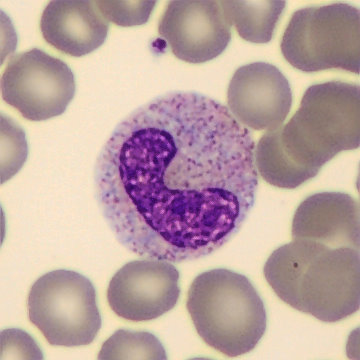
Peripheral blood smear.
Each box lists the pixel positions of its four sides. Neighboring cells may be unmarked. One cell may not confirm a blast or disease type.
left=93, top=87, right=261, bottom=265: neutrophil